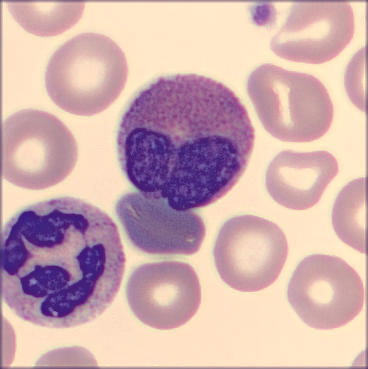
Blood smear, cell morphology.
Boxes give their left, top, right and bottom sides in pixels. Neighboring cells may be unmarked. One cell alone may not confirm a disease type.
Neutrophil: left=0, top=194, right=126, bottom=331
Eosinophil: left=114, top=70, right=254, bottom=212